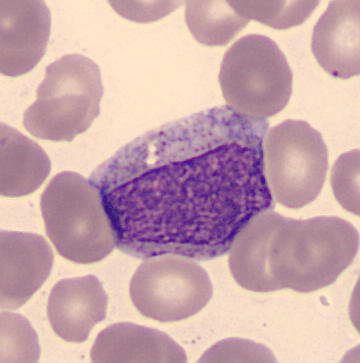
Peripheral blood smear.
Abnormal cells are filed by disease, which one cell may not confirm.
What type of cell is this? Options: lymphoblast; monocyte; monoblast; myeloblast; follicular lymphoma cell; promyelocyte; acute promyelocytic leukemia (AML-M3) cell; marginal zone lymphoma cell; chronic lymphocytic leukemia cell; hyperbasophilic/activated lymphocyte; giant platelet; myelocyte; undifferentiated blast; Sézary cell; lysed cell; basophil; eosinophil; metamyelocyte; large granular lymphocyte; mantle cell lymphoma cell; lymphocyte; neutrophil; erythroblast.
Large granular lymphocyte.